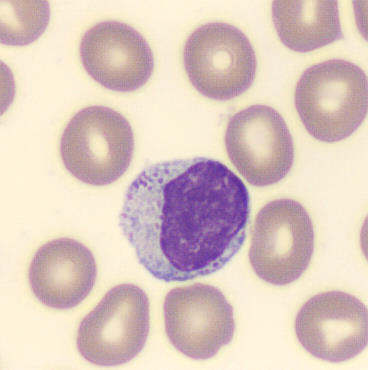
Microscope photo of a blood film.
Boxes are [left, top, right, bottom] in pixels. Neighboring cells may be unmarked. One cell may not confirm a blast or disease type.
Large granular lymphocyte: [117, 152, 254, 284]